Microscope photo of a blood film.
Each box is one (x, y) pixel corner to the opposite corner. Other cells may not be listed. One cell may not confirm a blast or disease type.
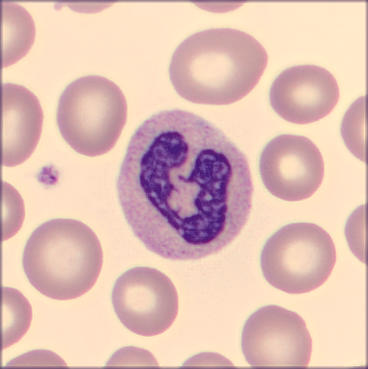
(115, 108) to (254, 263): neutrophil